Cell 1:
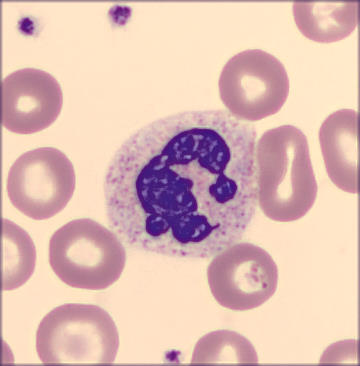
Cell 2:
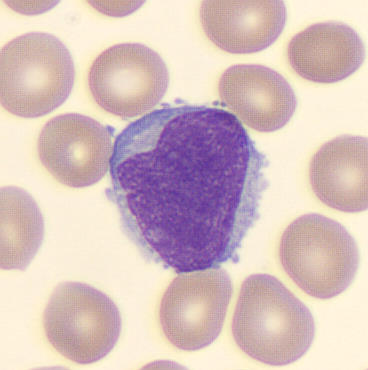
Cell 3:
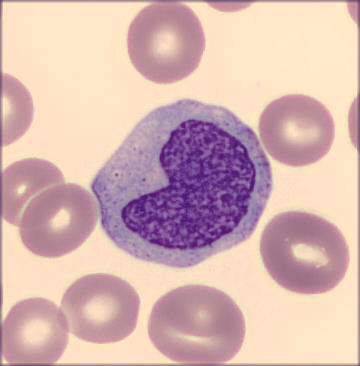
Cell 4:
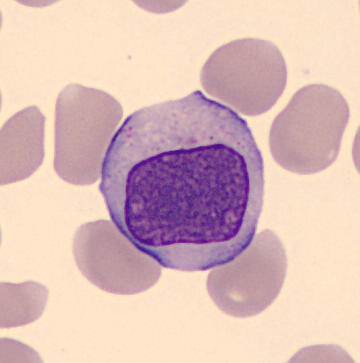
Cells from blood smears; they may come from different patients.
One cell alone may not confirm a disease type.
Cell 1: neutrophil
Cell 2: mantle cell lymphoma cell
Cell 3: monocyte
Cell 4: hyperbasophilic/activated lymphocyte